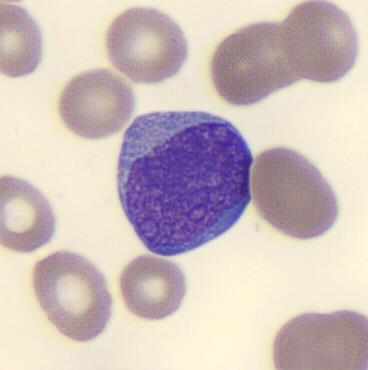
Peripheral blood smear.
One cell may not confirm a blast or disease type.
Cell type: myeloblast.